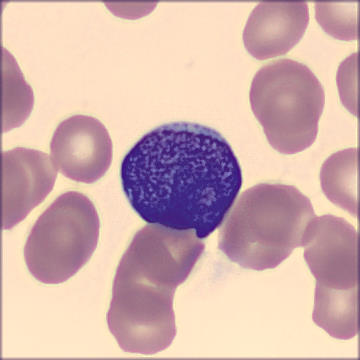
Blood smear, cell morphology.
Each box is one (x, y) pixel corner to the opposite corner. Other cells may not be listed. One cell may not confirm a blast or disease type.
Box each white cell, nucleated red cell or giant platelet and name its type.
Undifferentiated blast: (120, 119) to (243, 237)